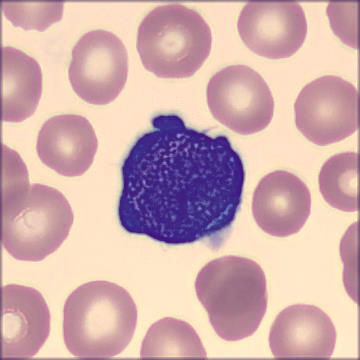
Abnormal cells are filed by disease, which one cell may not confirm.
Blood smear, cell morphology.
Cell type: lymphoblast.